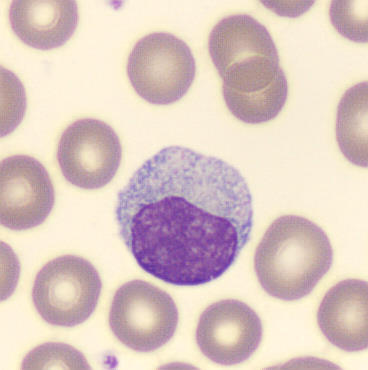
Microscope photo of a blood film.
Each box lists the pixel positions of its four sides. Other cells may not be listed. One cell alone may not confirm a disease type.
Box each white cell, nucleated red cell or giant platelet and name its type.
Large granular lymphocyte: left=113, top=140, right=257, bottom=289